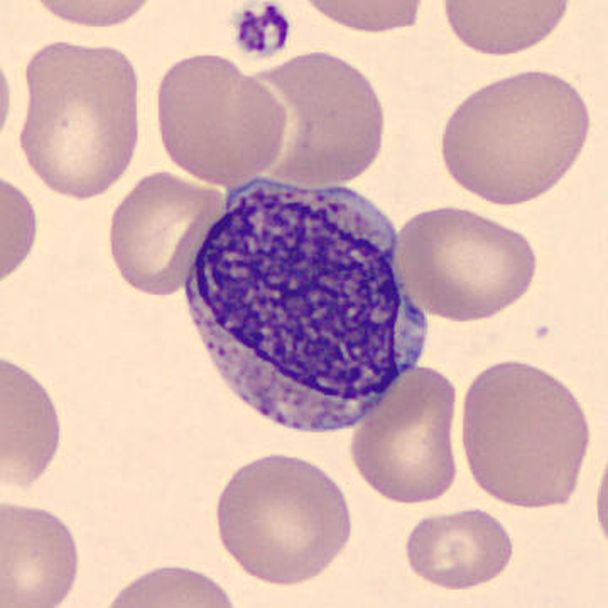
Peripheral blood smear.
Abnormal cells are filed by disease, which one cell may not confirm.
Classified as a myelocyte.